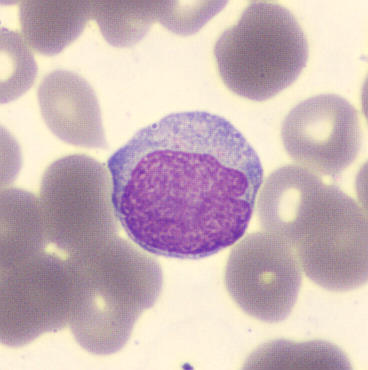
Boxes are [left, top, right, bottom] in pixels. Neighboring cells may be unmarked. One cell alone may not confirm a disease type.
Stained blood film.
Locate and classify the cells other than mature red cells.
Monoblast: [107, 108, 264, 259]